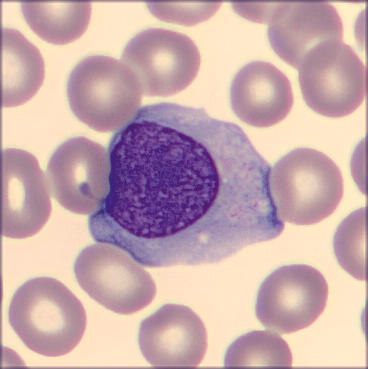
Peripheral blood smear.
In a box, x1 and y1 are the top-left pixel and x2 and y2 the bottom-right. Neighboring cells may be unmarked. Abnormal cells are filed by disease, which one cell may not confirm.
Hyperbasophilic/activated lymphocyte: x1=84 y1=101 x2=284 y2=269